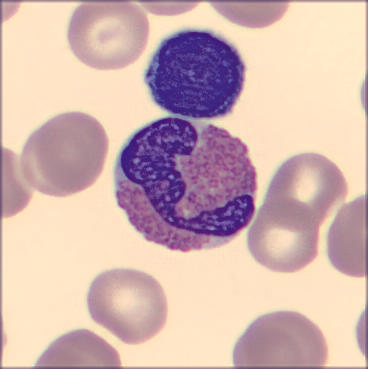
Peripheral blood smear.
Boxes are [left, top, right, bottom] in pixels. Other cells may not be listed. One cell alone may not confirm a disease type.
Eosinophil: [111, 116, 259, 255]
Lymphocyte: [144, 26, 244, 119]